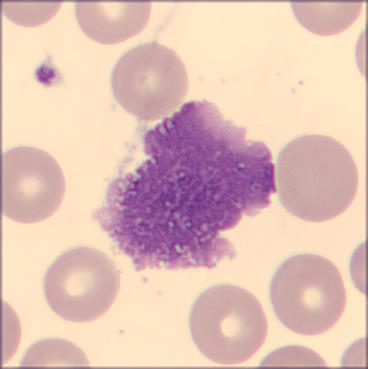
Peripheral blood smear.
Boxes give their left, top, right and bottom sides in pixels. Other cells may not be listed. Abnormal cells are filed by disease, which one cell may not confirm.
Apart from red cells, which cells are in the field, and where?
Lysed cell: left=96, top=101, right=274, bottom=273